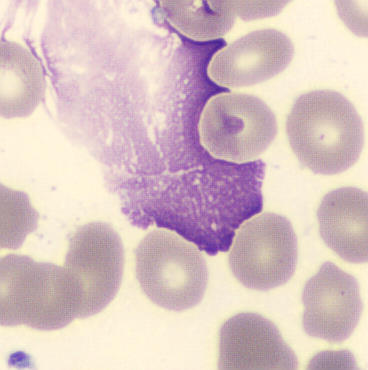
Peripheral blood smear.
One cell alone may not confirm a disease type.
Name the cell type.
Lysed cell.